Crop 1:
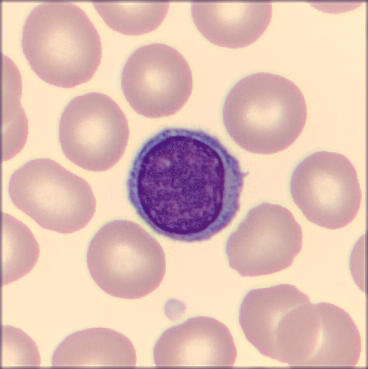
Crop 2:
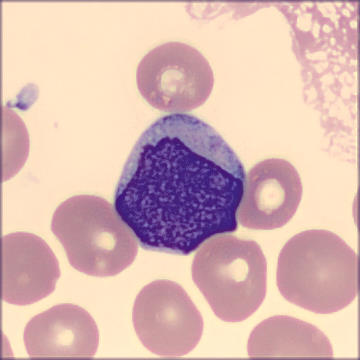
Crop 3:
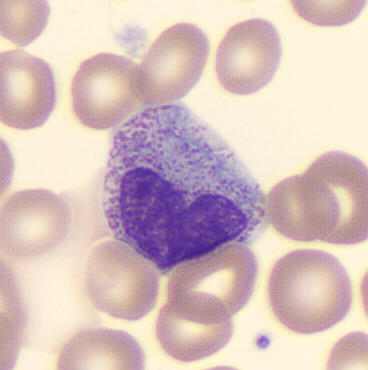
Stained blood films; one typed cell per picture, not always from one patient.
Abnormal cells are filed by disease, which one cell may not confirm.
Crop 1: lymphocyte
Crop 2: undifferentiated blast
Crop 3: metamyelocyte